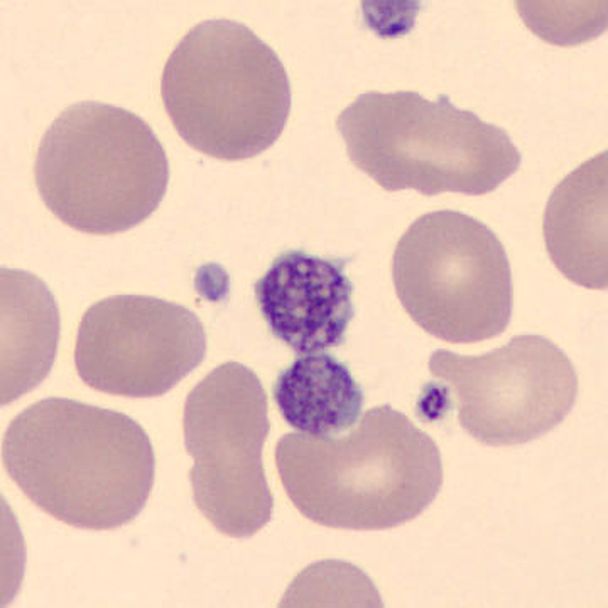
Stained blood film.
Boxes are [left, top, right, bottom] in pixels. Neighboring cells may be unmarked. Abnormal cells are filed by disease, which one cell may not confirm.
Giant platelet: [253, 252, 351, 352]
Giant platelet: [273, 350, 366, 435]